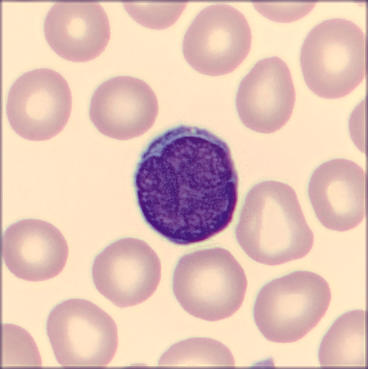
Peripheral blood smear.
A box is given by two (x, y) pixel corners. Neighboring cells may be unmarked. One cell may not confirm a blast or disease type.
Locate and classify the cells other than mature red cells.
Sézary cell: (131, 122)-(240, 246)